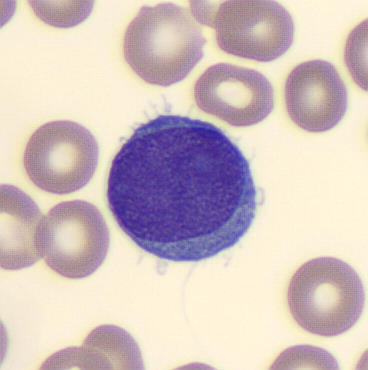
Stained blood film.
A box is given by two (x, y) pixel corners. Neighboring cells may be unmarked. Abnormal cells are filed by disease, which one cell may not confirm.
(103, 111)-(264, 264): undifferentiated blast